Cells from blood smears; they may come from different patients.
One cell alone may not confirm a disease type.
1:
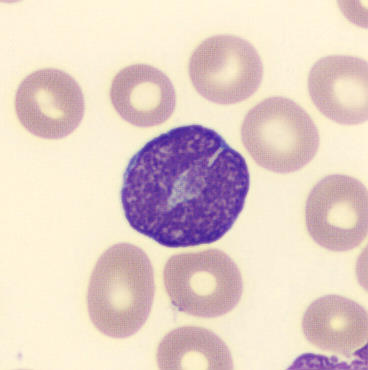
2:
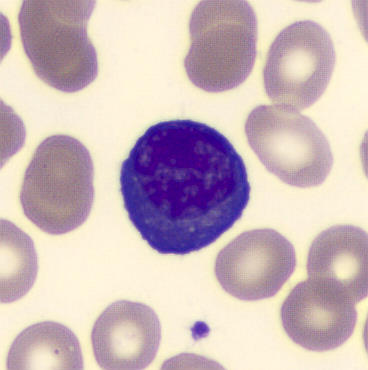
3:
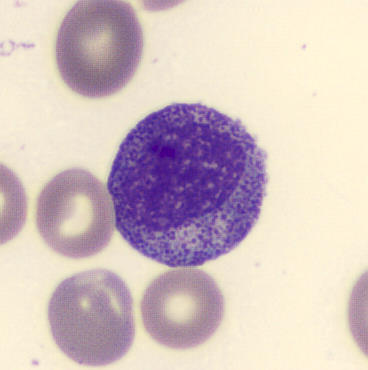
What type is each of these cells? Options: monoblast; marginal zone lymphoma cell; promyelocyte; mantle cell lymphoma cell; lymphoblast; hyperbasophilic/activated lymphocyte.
1: mantle cell lymphoma cell
2: hyperbasophilic/activated lymphocyte
3: promyelocyte